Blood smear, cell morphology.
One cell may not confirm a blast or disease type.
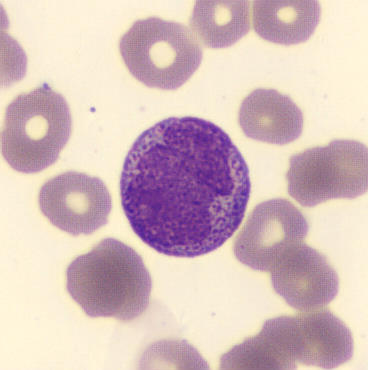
Classified as an acute promyelocytic leukemia (AML-M3) cell.